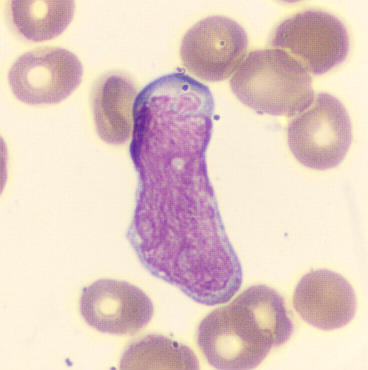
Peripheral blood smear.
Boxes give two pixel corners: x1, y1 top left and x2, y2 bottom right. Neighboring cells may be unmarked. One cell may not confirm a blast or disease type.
x1=125 y1=68 x2=242 y2=312: acute promyelocytic leukemia (AML-M3) cell